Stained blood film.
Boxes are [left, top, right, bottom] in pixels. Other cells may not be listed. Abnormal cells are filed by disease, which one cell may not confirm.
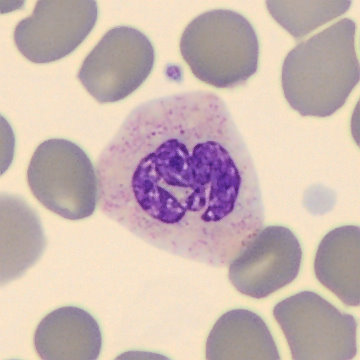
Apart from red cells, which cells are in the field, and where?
Neutrophil: [92, 87, 264, 270]